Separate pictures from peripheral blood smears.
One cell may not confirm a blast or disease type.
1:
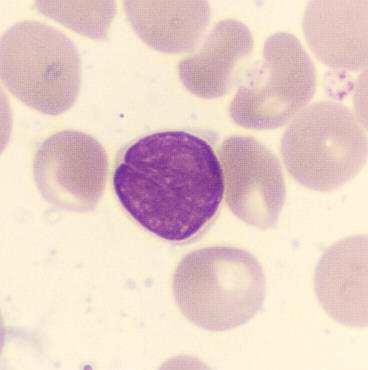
Sézary cell.
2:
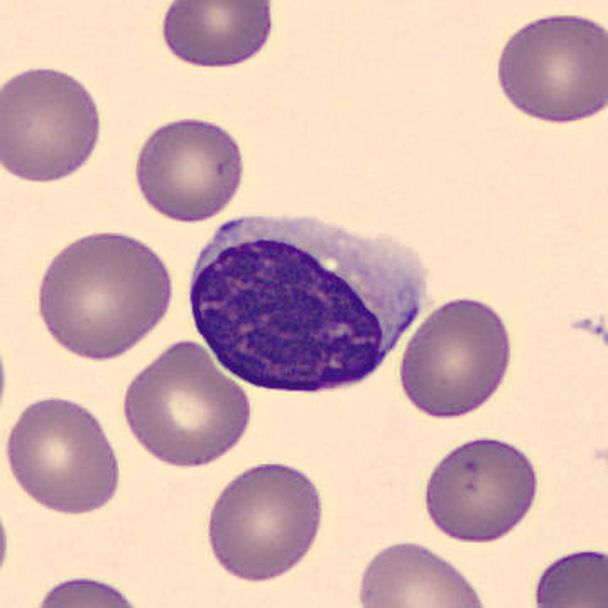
Marginal zone lymphoma cell.